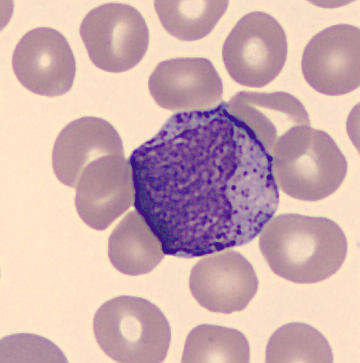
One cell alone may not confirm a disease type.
Stained blood film.
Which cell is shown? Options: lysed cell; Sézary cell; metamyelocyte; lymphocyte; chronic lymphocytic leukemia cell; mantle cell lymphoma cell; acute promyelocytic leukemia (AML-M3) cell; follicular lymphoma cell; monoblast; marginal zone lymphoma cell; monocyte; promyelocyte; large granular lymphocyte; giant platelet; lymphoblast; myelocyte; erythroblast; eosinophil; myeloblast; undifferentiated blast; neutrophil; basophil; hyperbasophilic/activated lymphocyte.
Promyelocyte.